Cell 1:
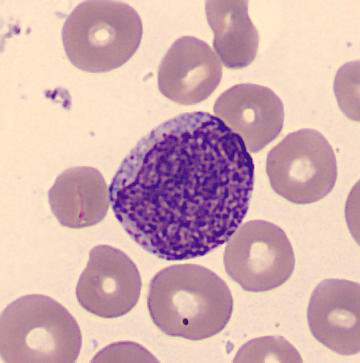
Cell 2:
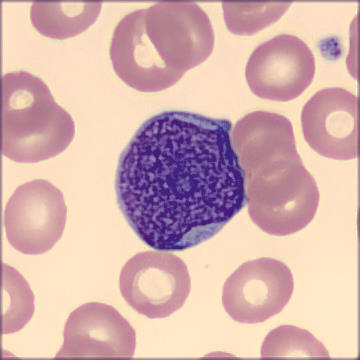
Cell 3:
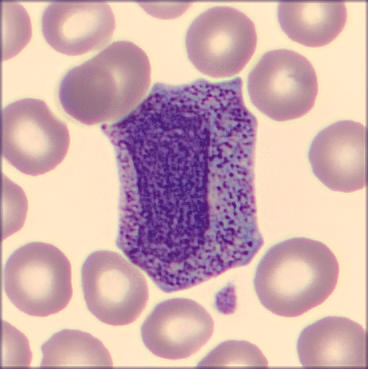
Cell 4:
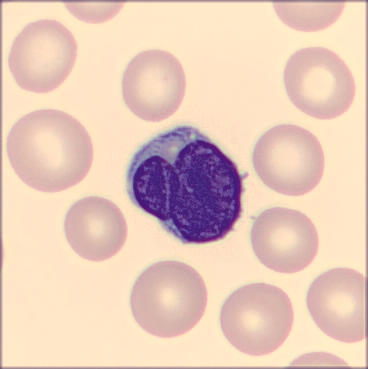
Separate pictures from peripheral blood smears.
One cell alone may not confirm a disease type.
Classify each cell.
Cell 1: myelocyte
Cell 2: undifferentiated blast
Cell 3: myelocyte
Cell 4: Sézary cell